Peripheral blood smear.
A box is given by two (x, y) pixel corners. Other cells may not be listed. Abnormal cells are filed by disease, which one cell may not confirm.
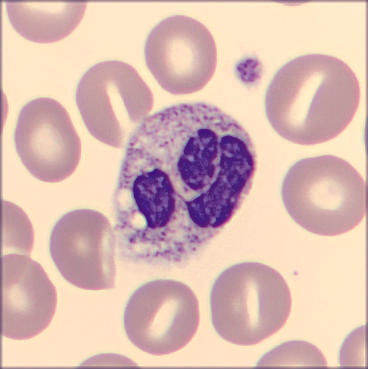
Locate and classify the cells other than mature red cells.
Neutrophil: (111, 100)-(255, 267)